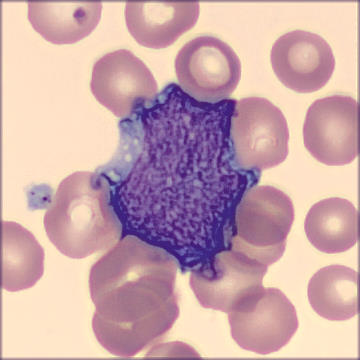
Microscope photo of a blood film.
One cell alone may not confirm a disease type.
Cell type: lymphoblast.